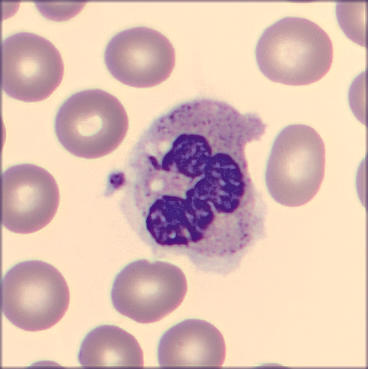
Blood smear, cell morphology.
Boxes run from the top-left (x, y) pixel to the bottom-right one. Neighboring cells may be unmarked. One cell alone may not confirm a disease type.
Neutrophil: (123, 98) to (267, 276)